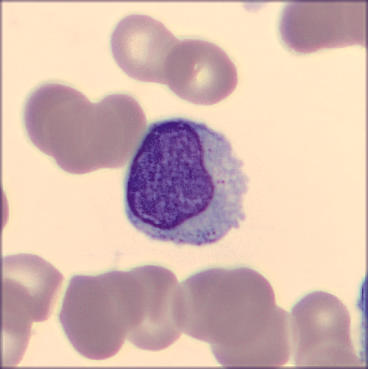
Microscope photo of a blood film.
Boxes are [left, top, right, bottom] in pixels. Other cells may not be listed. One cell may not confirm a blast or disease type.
[122, 115, 247, 248]: large granular lymphocyte
[354, 255, 367, 366]: large granular lymphocyte